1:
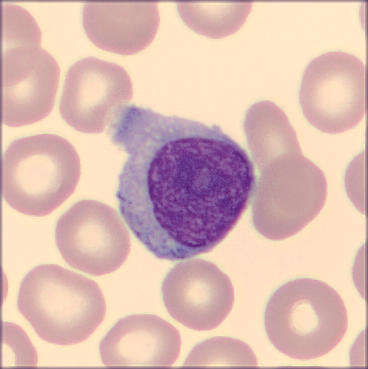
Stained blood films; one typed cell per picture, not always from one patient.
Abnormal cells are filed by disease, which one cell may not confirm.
Hyperbasophilic/activated lymphocyte.
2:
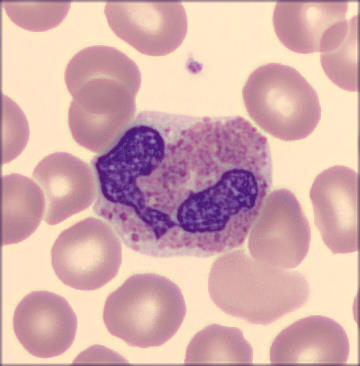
Eosinophil.
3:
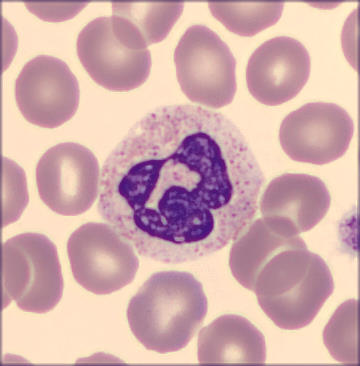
Neutrophil.
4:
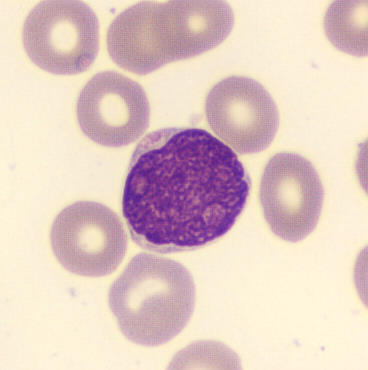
Myeloblast.
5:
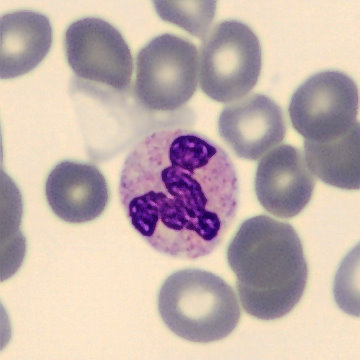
Neutrophil.
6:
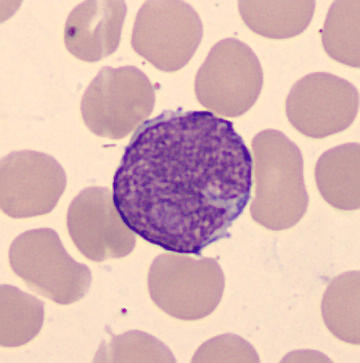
Mantle cell lymphoma cell.
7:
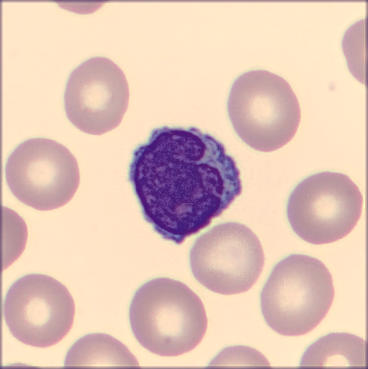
Lymphoblast.
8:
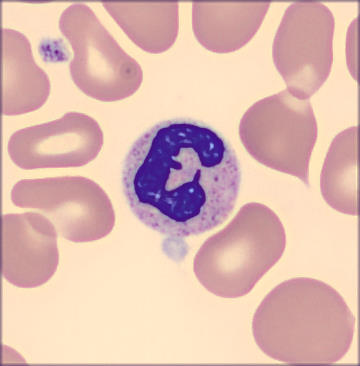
Neutrophil.